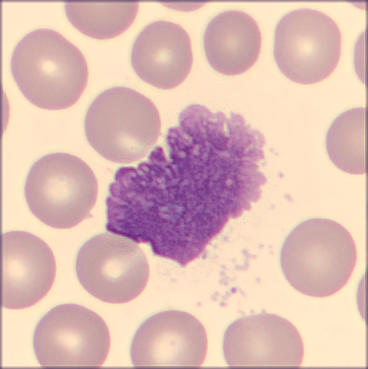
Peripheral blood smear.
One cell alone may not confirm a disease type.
Cell type: lysed cell.